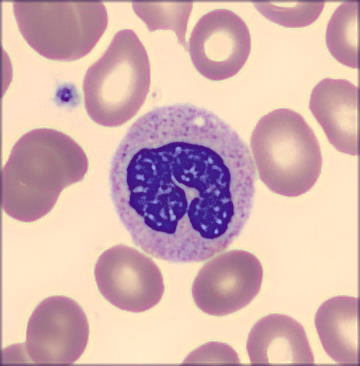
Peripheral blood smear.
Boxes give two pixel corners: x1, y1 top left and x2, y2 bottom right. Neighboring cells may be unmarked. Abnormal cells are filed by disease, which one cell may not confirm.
Neutrophil: x1=108 y1=104 x2=256 y2=265